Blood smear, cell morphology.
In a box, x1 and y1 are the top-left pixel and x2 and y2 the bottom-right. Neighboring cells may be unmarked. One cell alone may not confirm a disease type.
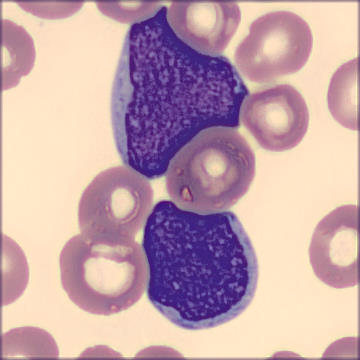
x1=108 y1=9 x2=248 y2=181: undifferentiated blast
x1=141 y1=195 x2=259 y2=330: undifferentiated blast